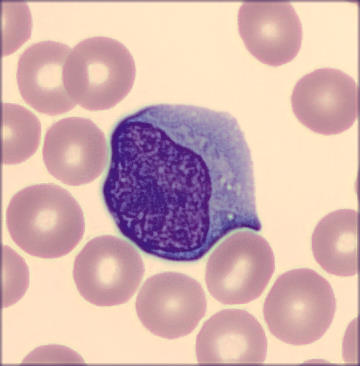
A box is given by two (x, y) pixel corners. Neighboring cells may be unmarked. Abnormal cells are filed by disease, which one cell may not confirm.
Blood smear, cell morphology.
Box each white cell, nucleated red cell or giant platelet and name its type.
Hyperbasophilic/activated lymphocyte: (100, 102)-(257, 263)